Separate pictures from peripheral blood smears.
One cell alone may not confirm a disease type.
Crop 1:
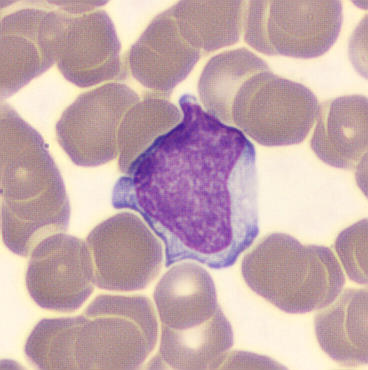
Hyperbasophilic/activated lymphocyte.
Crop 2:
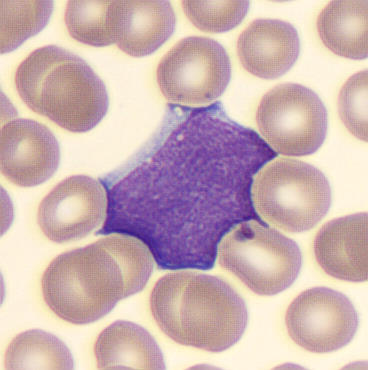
Mantle cell lymphoma cell.